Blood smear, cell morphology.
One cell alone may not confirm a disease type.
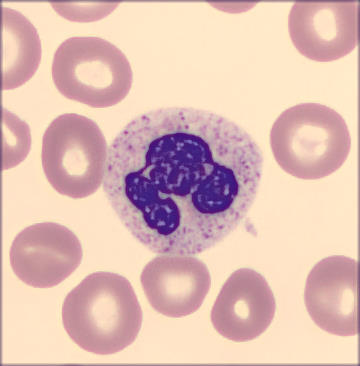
Cell type: neutrophil.